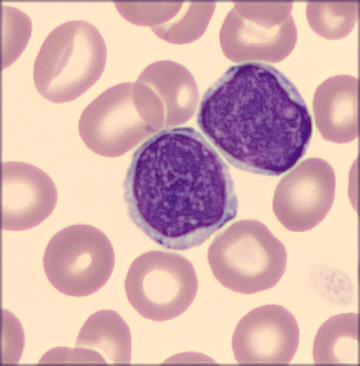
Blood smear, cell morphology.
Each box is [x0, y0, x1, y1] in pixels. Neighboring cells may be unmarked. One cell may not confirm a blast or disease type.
Chronic lymphocytic leukemia cell: [123, 126, 237, 252]
Chronic lymphocytic leukemia cell: [199, 61, 312, 176]